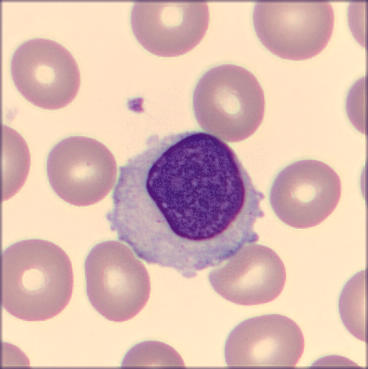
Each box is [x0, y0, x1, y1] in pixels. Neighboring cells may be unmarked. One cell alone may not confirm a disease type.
Microscope photo of a blood film.
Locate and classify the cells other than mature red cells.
Hyperbasophilic/activated lymphocyte: [108, 129, 260, 278]